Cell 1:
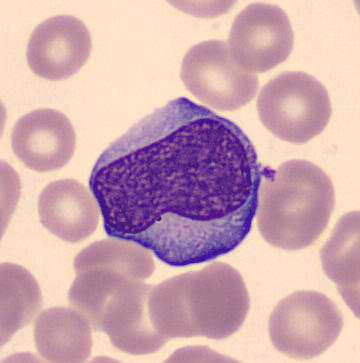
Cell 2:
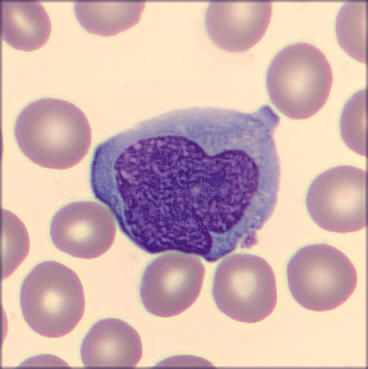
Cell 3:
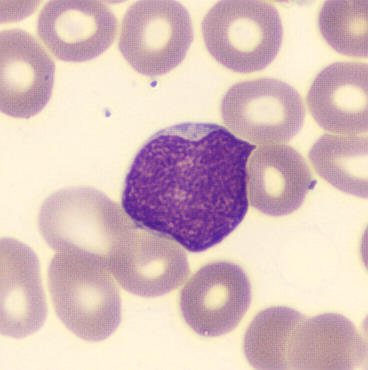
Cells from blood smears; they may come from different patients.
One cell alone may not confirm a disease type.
Cell 1: hyperbasophilic/activated lymphocyte
Cell 2: hyperbasophilic/activated lymphocyte
Cell 3: undifferentiated blast